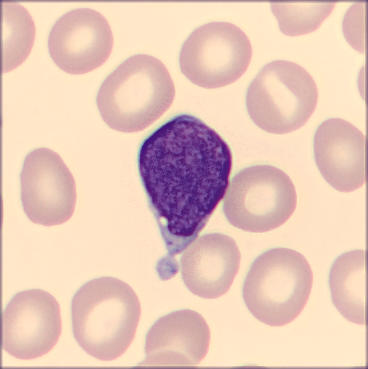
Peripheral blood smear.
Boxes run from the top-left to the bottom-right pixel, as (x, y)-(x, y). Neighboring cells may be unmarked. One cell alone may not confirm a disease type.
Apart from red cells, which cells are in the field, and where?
Sézary cell: (135, 111)-(232, 253)